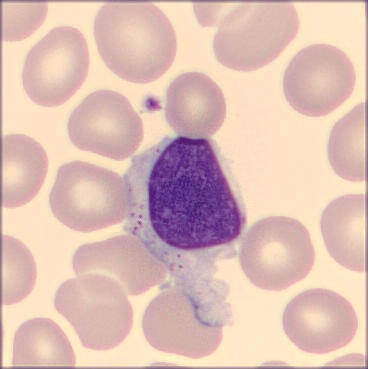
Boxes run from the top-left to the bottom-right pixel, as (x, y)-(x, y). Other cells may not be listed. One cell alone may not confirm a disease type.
Stained blood film.
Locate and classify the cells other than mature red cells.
Large granular lymphocyte: (125, 133)-(245, 280)